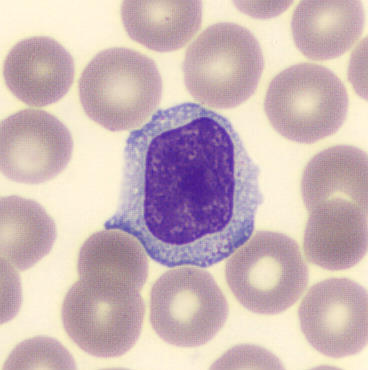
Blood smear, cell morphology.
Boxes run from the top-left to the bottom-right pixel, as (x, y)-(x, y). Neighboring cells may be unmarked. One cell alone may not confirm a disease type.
(112, 100)-(262, 269): hyperbasophilic/activated lymphocyte